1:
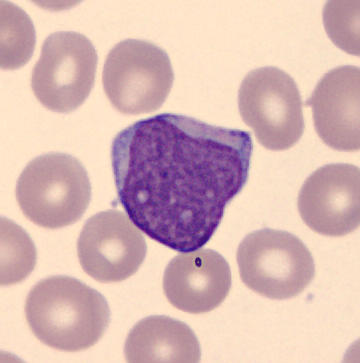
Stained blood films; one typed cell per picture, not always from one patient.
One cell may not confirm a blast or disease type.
Lymphoblast.
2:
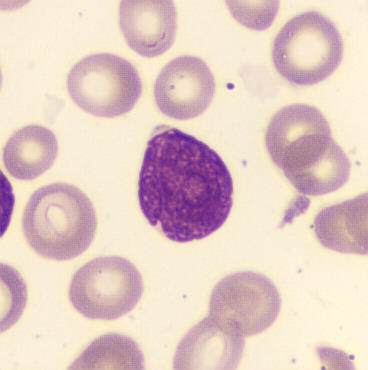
Lymphoblast.